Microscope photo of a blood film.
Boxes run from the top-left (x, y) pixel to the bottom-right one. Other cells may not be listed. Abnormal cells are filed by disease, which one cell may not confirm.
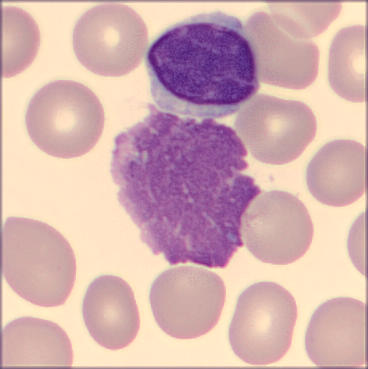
(105, 111) to (253, 258): lysed cell
(146, 10) to (259, 123): chronic lymphocytic leukemia cell